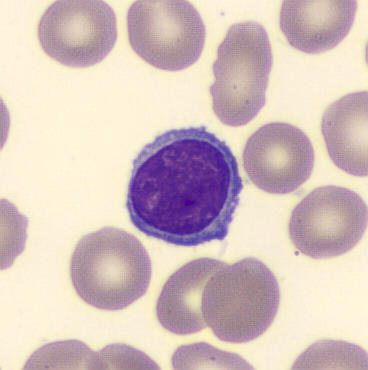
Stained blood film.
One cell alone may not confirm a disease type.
Lymphocyte.